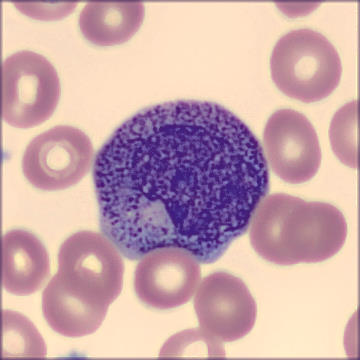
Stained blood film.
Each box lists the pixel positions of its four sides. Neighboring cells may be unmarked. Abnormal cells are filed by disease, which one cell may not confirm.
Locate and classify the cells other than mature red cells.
Promyelocyte: left=89, top=96, right=271, bottom=267